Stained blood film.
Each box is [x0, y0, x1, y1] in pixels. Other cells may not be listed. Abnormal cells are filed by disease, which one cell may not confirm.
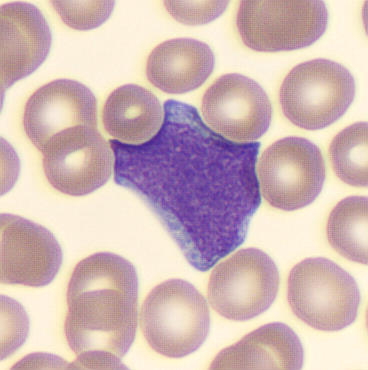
[108, 98, 266, 273]: mantle cell lymphoma cell